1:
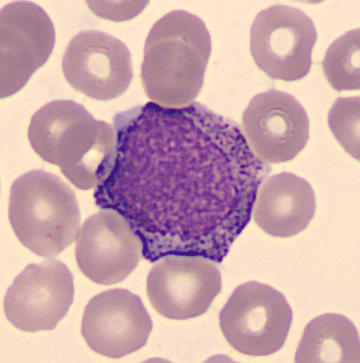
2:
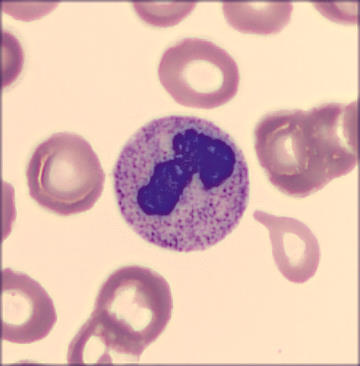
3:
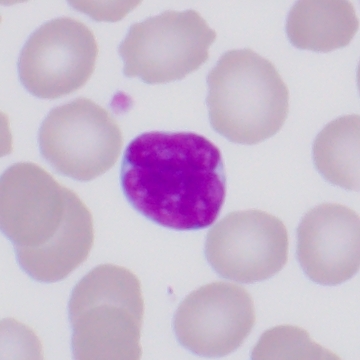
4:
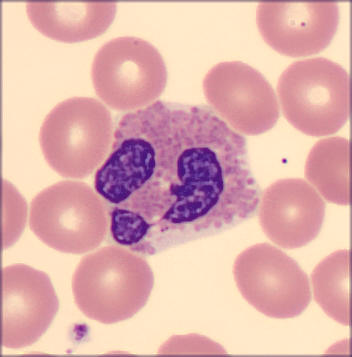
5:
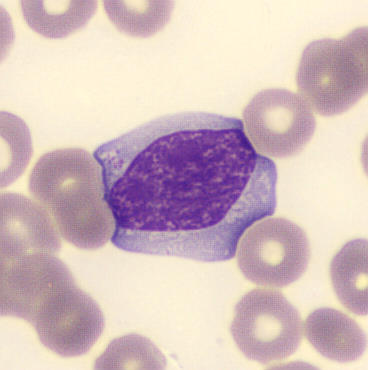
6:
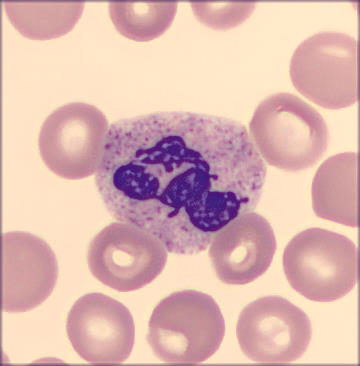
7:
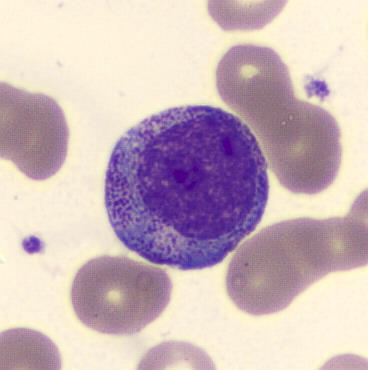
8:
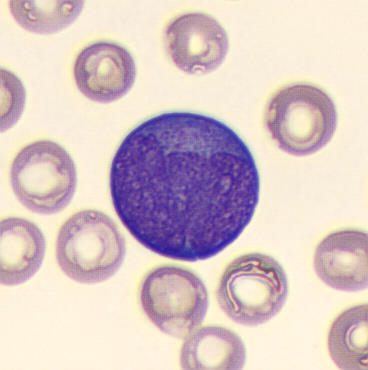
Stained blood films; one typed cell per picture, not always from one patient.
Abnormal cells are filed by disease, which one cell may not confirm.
1: promyelocyte
2: neutrophil
3: follicular lymphoma cell
4: eosinophil
5: hyperbasophilic/activated lymphocyte
6: neutrophil
7: promyelocyte
8: acute promyelocytic leukemia (AML-M3) cell